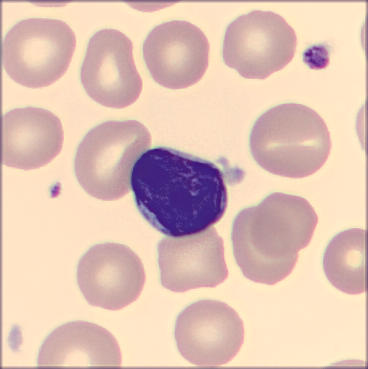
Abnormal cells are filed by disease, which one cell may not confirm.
Blood smear, cell morphology.
The cell is a chronic lymphocytic leukemia cell.